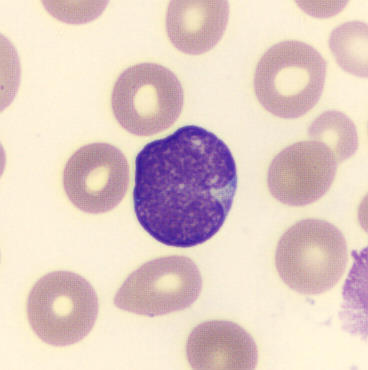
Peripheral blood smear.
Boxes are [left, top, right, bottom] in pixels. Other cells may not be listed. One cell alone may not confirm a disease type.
Mantle cell lymphoma cell: [130, 122, 241, 249]